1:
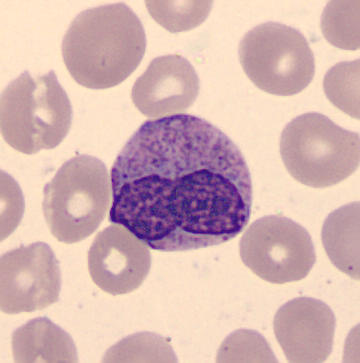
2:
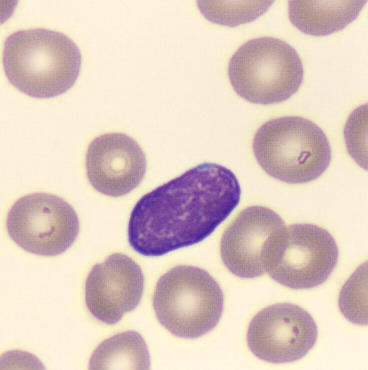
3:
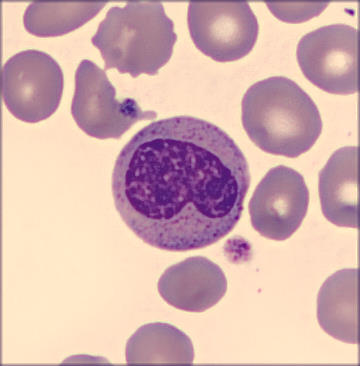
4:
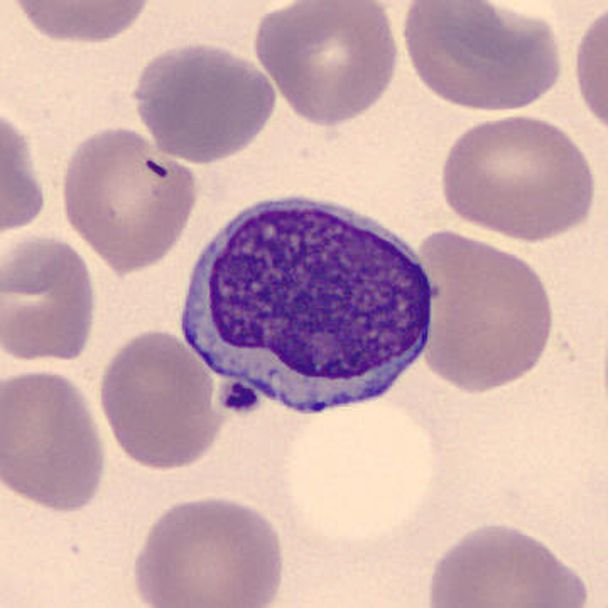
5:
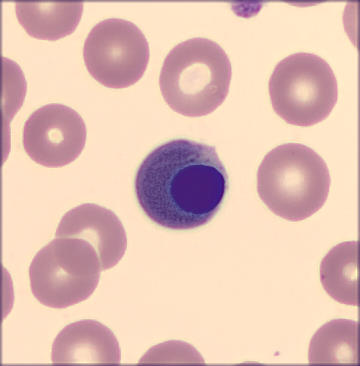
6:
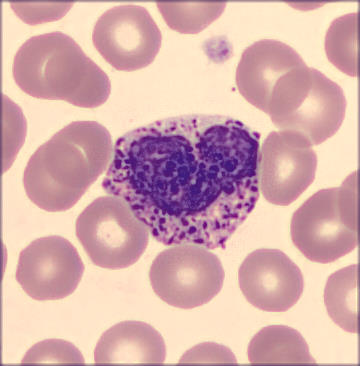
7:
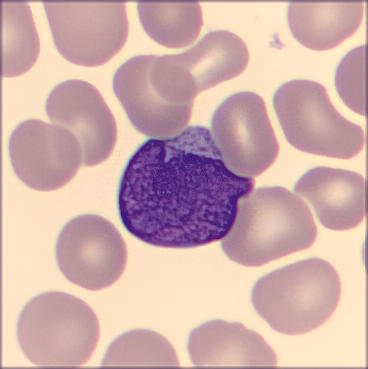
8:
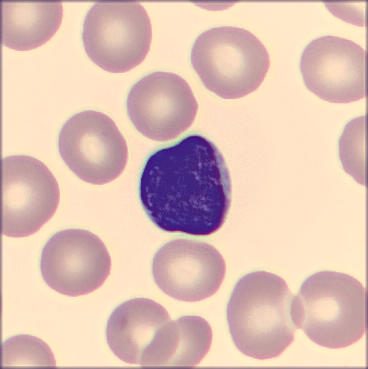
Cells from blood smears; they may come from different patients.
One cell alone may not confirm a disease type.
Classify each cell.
1: metamyelocyte
2: lymphoblast
3: metamyelocyte
4: marginal zone lymphoma cell
5: erythroblast
6: basophil
7: myeloblast
8: chronic lymphocytic leukemia cell